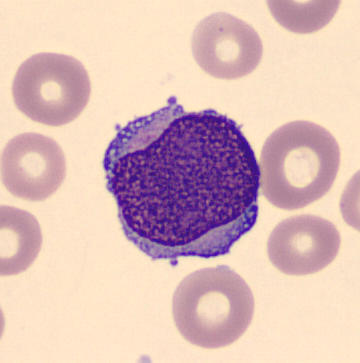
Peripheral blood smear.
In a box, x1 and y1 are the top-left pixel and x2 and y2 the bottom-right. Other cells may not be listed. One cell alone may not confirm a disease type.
Monoblast: x1=101 y1=100 x2=261 y2=263